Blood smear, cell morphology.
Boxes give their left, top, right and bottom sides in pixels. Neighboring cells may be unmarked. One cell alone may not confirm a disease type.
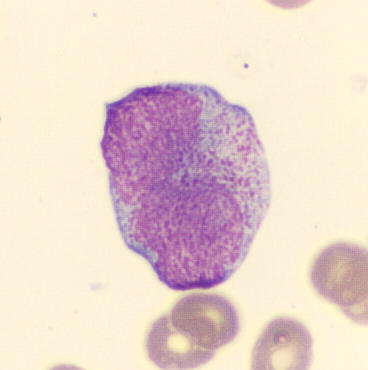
left=98, top=79, right=273, bottom=294: acute promyelocytic leukemia (AML-M3) cell